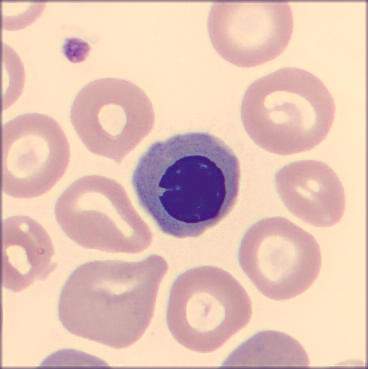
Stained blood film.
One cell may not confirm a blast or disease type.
The cell is an erythroblast.